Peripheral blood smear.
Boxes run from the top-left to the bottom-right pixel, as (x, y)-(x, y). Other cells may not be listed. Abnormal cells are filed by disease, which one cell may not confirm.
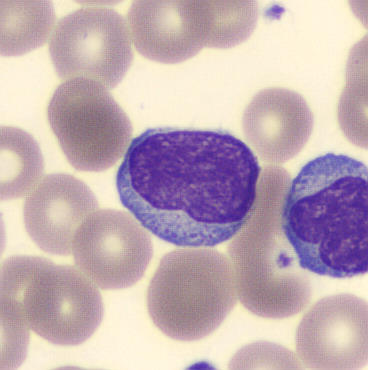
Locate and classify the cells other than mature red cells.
Hyperbasophilic/activated lymphocyte: (115, 122)-(262, 249)
Hyperbasophilic/activated lymphocyte: (277, 130)-(362, 287)